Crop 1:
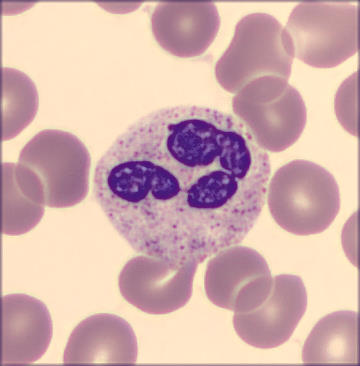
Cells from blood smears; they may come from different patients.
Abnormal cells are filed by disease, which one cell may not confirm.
Neutrophil.
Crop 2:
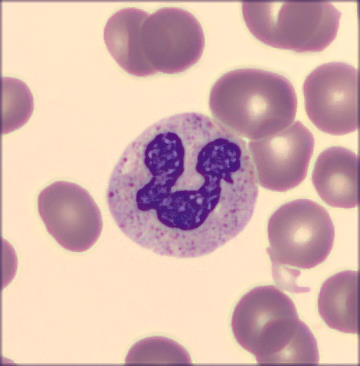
Neutrophil.
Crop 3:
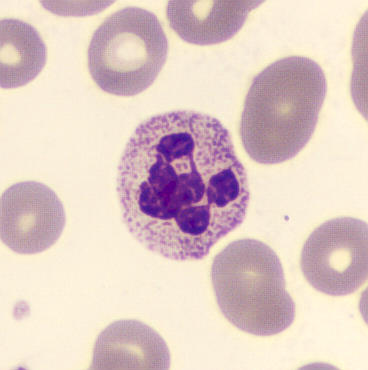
Neutrophil.